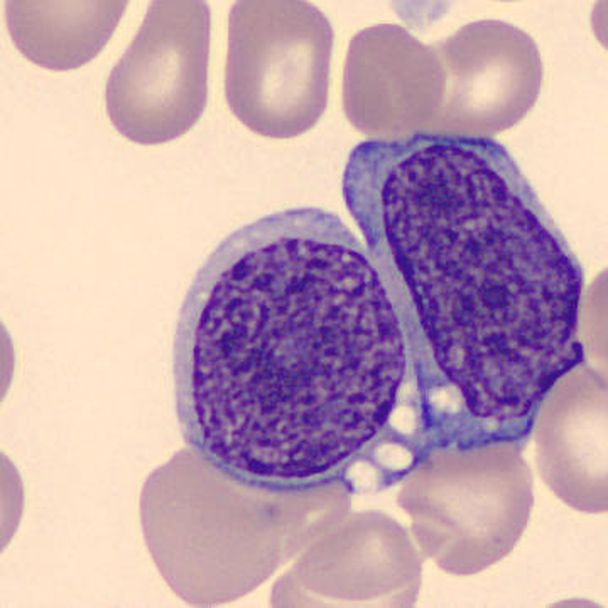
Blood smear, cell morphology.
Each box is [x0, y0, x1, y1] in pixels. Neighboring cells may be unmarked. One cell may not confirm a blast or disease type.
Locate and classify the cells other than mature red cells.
Monoblast: [165, 190, 475, 501]
Monoblast: [336, 127, 586, 465]